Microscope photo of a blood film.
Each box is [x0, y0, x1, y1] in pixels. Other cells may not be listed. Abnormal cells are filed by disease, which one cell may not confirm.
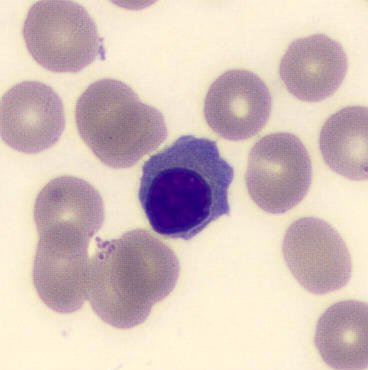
Erythroblast: [137, 133, 235, 241]